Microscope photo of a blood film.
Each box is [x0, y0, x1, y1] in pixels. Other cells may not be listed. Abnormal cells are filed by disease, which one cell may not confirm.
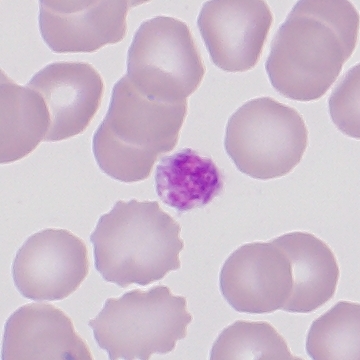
Giant platelet: [154, 149, 224, 211]